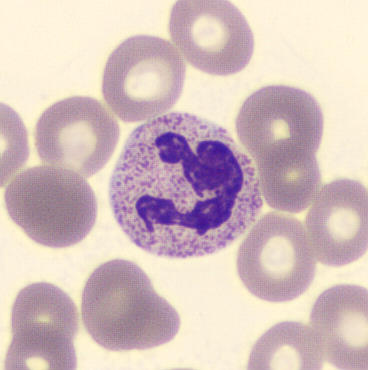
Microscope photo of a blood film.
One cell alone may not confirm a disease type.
Neutrophil.